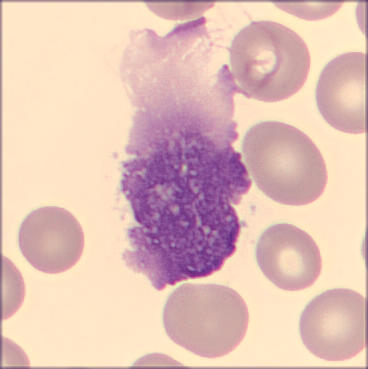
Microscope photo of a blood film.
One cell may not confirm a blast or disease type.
Cell type: lysed cell.